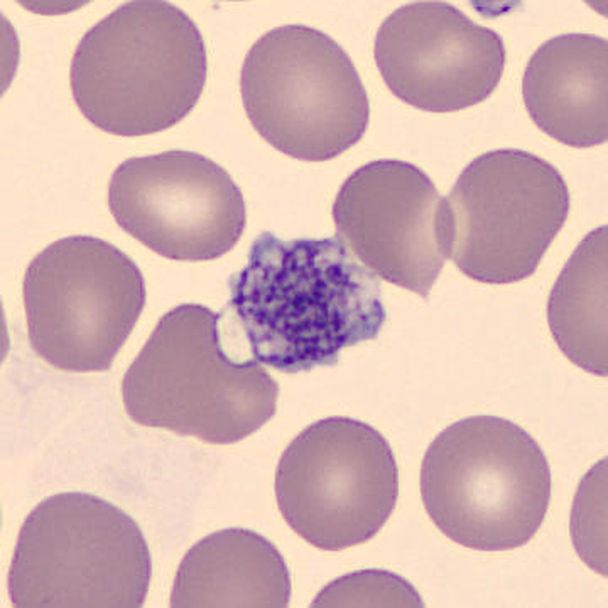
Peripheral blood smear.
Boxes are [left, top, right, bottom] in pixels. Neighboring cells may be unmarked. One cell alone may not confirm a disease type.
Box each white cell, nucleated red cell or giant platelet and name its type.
Giant platelet: [225, 230, 384, 374]